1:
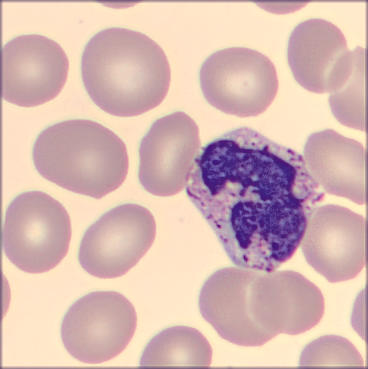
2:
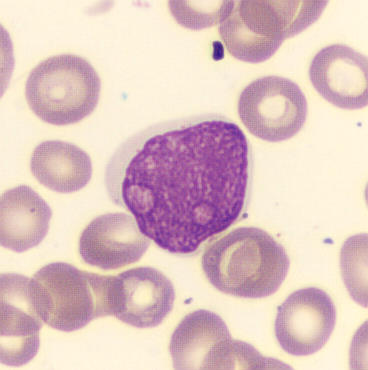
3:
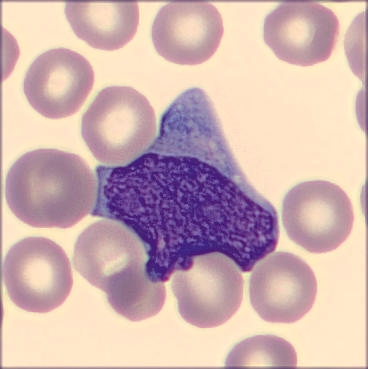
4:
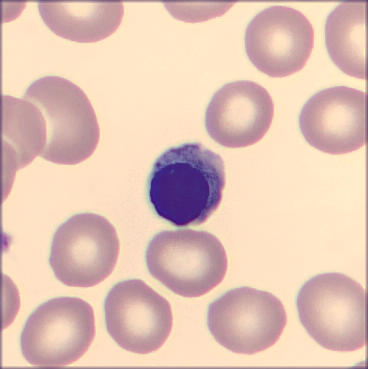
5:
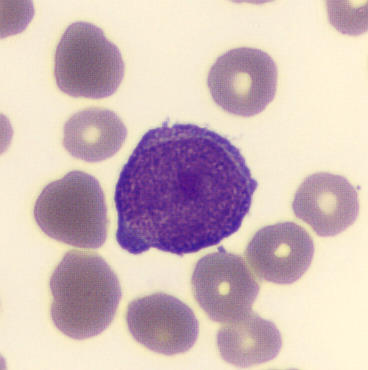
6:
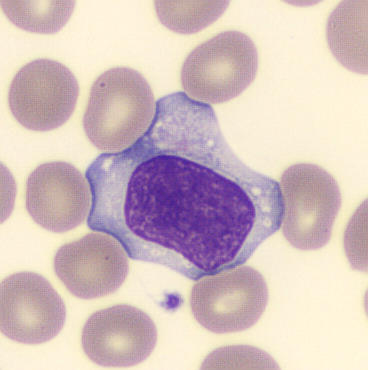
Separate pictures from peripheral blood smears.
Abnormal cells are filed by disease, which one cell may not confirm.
1: basophil
2: lymphoblast
3: myeloblast
4: erythroblast
5: acute promyelocytic leukemia (AML-M3) cell
6: hyperbasophilic/activated lymphocyte